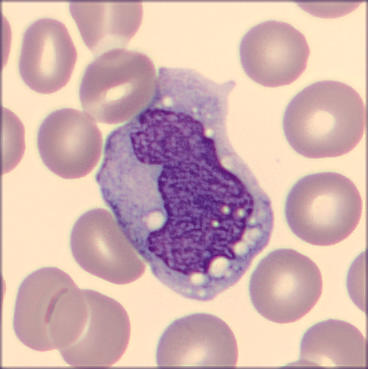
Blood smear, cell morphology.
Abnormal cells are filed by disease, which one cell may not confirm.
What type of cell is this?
The cell is a monocyte.